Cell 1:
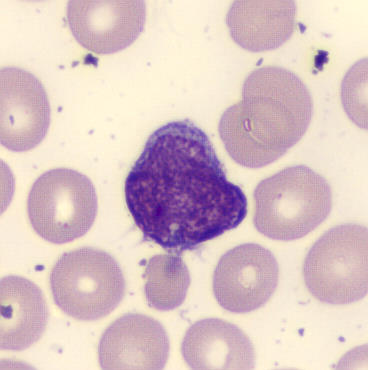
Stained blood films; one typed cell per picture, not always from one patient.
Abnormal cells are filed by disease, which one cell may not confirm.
Lymphoblast.
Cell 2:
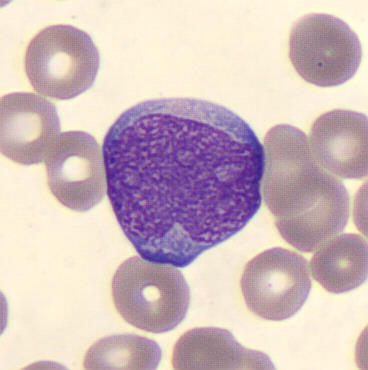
Myeloblast.
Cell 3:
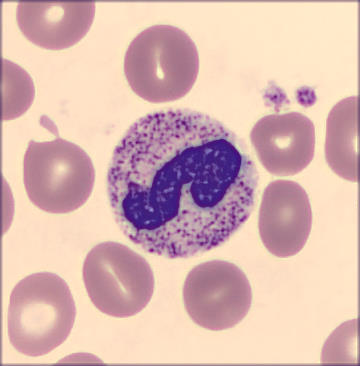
Neutrophil.
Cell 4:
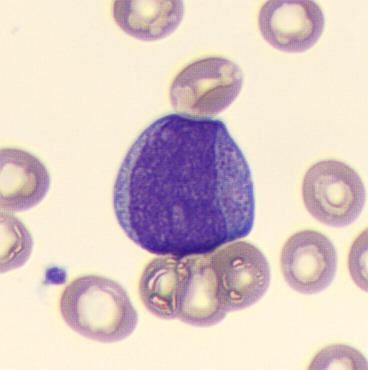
Acute promyelocytic leukemia (AML-M3) cell.